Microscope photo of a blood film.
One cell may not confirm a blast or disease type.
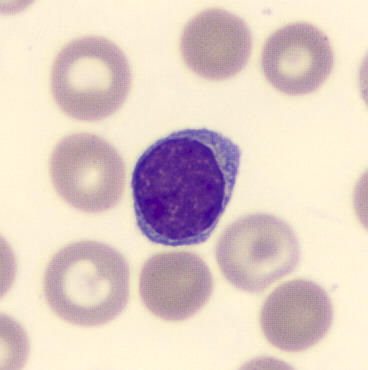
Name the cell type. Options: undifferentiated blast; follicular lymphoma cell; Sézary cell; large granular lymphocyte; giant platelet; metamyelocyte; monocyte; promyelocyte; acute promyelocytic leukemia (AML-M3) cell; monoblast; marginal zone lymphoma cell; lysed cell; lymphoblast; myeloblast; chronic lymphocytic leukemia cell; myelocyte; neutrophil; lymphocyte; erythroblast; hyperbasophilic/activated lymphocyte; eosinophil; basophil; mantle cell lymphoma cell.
This is a lymphocyte.